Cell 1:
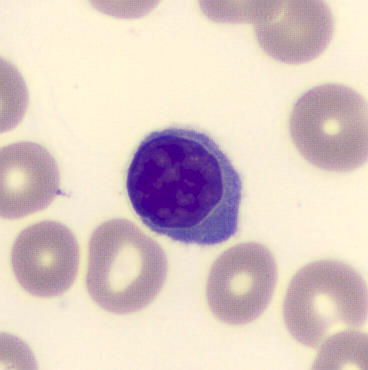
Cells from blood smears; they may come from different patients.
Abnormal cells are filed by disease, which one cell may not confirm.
Lymphocyte.
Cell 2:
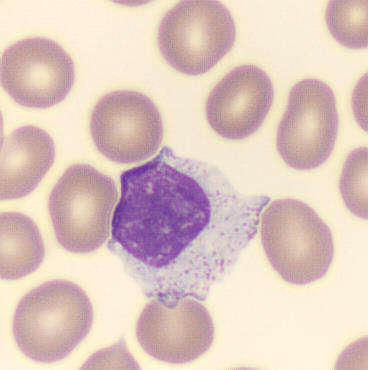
Large granular lymphocyte.